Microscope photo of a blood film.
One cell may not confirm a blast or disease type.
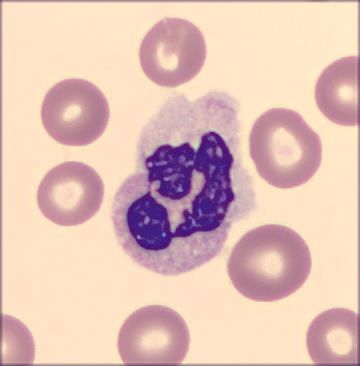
Cell type: neutrophil.